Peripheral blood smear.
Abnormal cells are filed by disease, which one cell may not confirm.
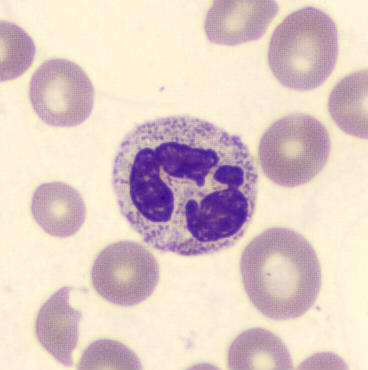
Neutrophil.